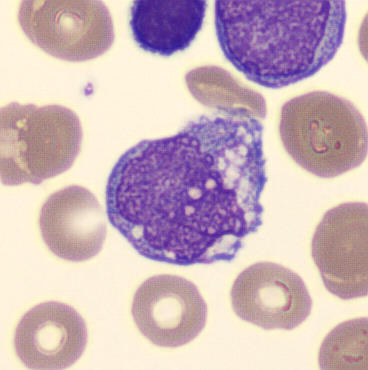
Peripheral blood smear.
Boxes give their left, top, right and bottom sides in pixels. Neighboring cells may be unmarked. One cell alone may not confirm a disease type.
Monoblast: left=100, top=112, right=272, bottom=269
Monoblast: left=209, top=0, right=335, bottom=87